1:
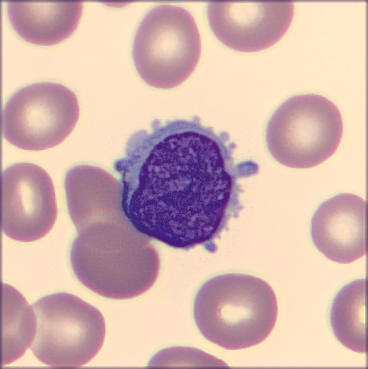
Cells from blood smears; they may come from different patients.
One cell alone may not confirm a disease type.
Marginal zone lymphoma cell.
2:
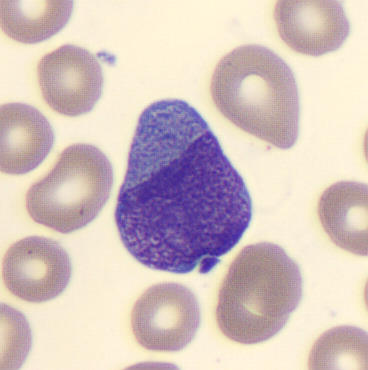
Myeloblast.
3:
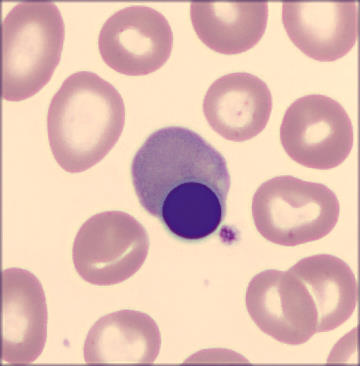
Erythroblast.
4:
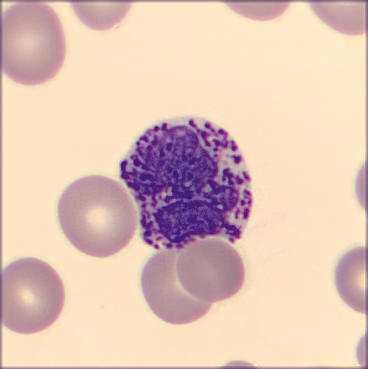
Basophil.
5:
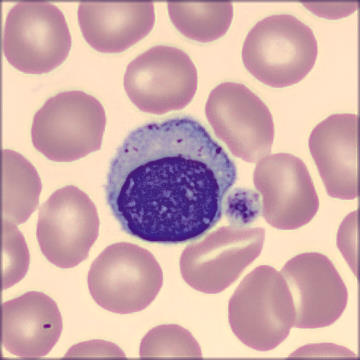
Large granular lymphocyte.
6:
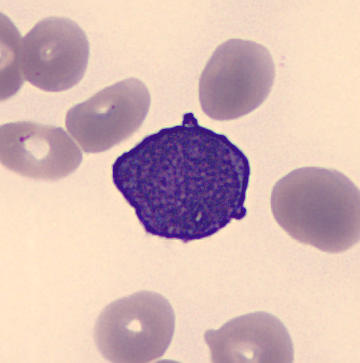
Acute promyelocytic leukemia (AML-M3) cell.
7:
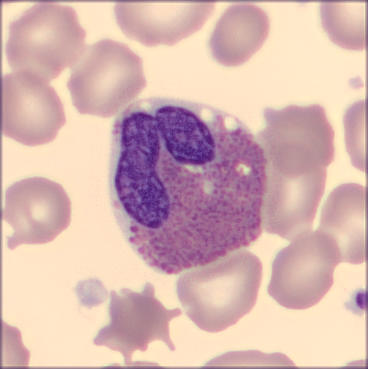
Eosinophil.
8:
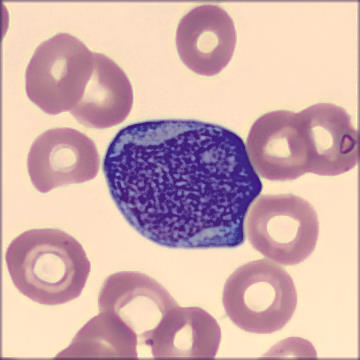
Undifferentiated blast.